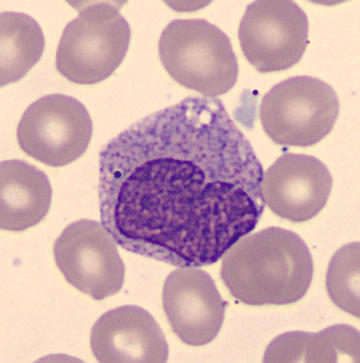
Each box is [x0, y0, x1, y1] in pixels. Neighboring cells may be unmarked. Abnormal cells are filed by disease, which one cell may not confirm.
Microscope photo of a blood film.
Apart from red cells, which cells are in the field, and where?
Metamyelocyte: [94, 96, 267, 270]